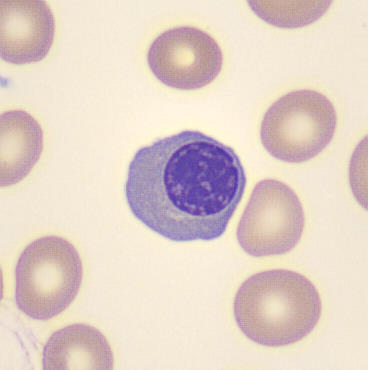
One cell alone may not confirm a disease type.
Stained blood film.
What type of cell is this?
Erythroblast.